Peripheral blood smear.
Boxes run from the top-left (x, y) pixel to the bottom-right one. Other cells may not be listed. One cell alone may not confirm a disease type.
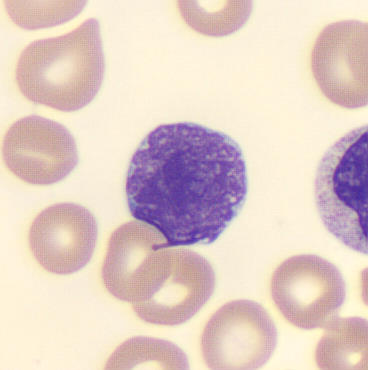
Lymphoblast: (123, 118) to (252, 248)